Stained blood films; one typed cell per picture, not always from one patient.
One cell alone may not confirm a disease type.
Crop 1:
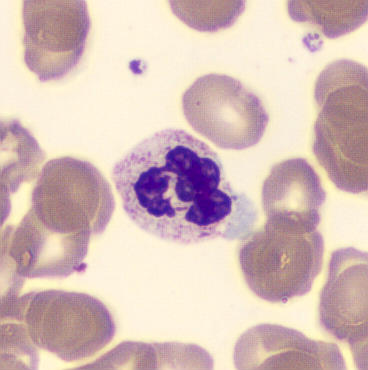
Neutrophil.
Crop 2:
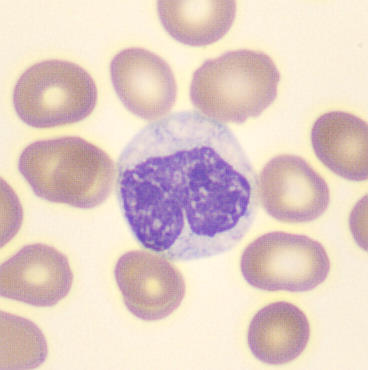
Metamyelocyte.
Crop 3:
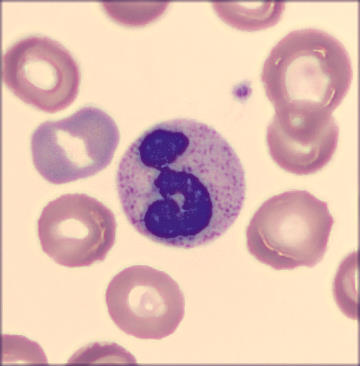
Neutrophil.
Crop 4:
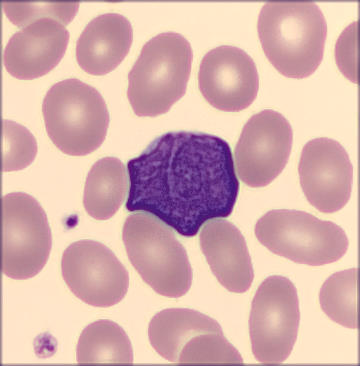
Lymphoblast.